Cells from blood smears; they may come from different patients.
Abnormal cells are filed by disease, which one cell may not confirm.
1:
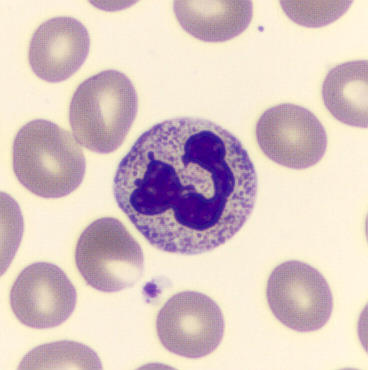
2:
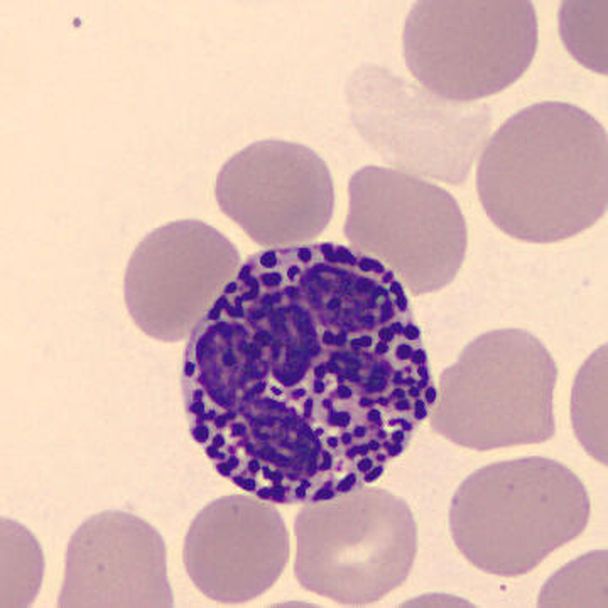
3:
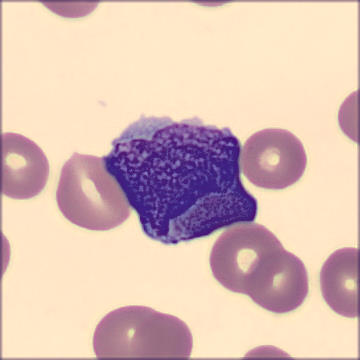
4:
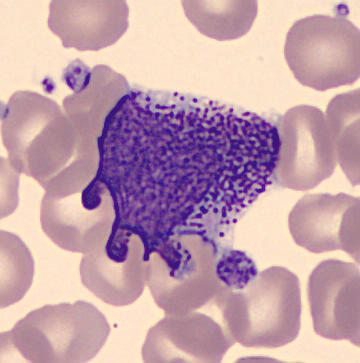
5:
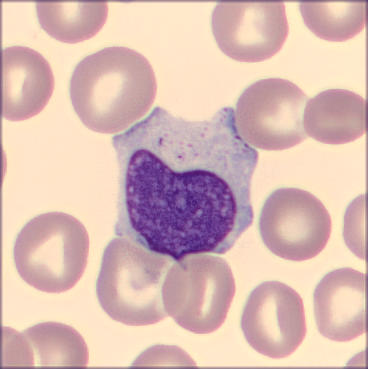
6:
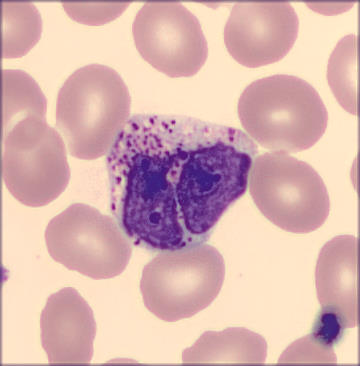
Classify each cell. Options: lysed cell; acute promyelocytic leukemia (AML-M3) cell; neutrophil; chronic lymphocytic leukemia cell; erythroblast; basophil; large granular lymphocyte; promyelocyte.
1: neutrophil
2: basophil
3: acute promyelocytic leukemia (AML-M3) cell
4: promyelocyte
5: large granular lymphocyte
6: basophil